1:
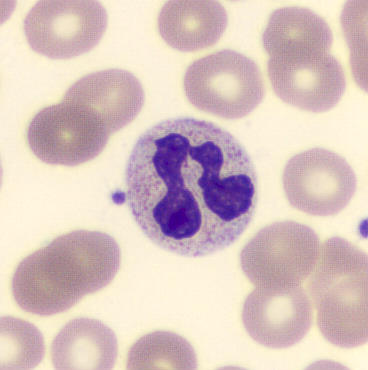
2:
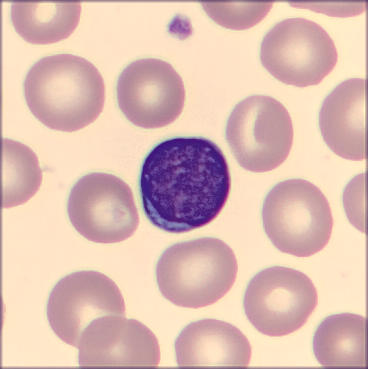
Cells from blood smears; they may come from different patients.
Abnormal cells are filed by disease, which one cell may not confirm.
1: neutrophil
2: follicular lymphoma cell